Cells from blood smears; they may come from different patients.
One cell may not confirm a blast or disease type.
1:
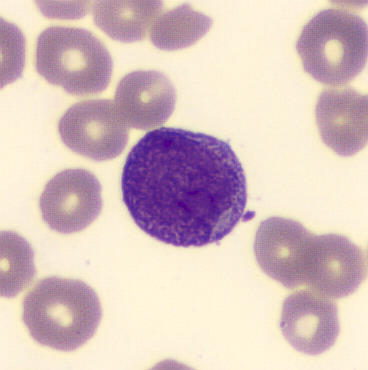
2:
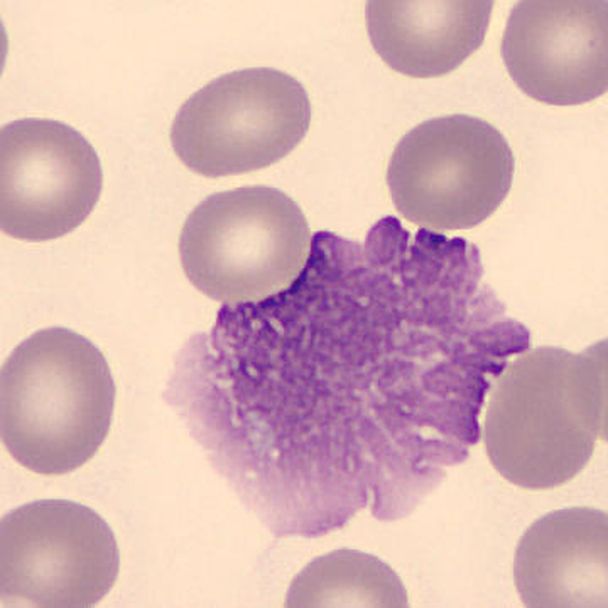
1: acute promyelocytic leukemia (AML-M3) cell
2: lysed cell